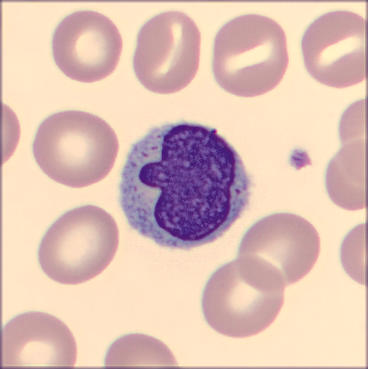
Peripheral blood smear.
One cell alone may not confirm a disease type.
The cell is a large granular lymphocyte.